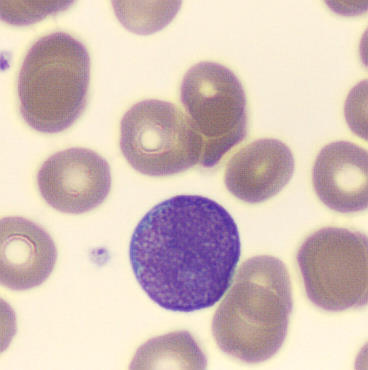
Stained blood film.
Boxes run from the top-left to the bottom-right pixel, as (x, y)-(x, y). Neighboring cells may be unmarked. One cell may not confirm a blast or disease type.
Undifferentiated blast: (126, 190)-(243, 315)